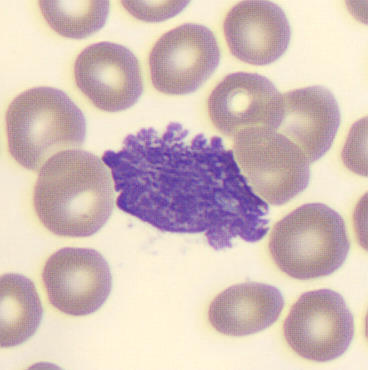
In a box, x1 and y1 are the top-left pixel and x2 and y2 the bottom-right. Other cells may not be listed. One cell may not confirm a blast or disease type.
Microscope photo of a blood film.
x1=101 y1=119 x2=270 y2=255: lysed cell